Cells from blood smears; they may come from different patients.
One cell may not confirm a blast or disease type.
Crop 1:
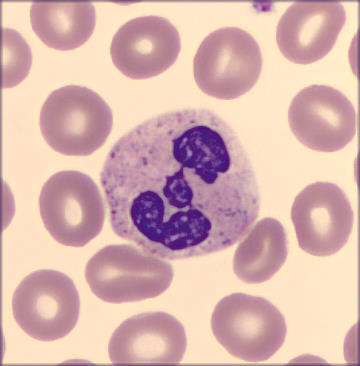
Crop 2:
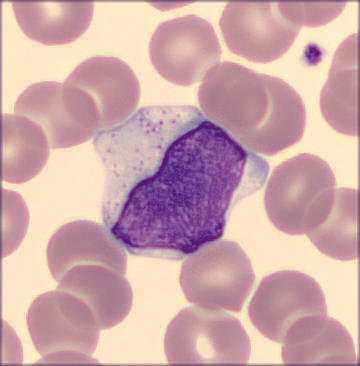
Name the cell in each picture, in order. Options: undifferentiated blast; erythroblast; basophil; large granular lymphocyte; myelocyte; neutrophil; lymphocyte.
Crop 1: neutrophil
Crop 2: large granular lymphocyte